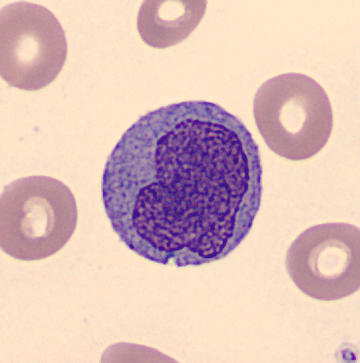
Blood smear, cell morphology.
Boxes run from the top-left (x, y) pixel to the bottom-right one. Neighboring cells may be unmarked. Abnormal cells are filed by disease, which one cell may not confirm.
Monoblast: (99, 98) to (265, 269)